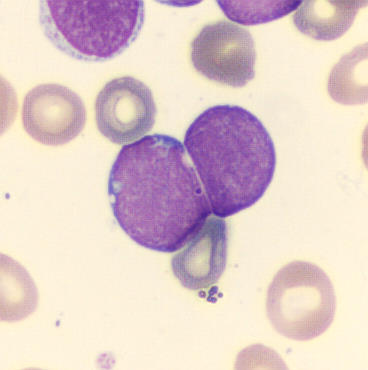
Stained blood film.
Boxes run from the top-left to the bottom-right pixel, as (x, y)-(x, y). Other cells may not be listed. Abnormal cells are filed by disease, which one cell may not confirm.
Lymphoblast: (106, 133)-(205, 252)
Lymphoblast: (184, 101)-(278, 217)